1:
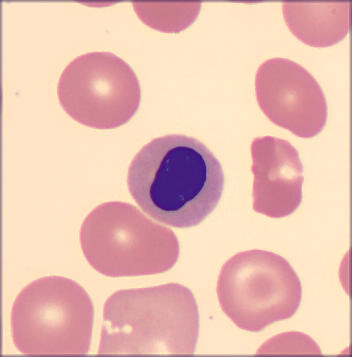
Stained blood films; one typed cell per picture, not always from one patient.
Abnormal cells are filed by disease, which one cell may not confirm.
Erythroblast.
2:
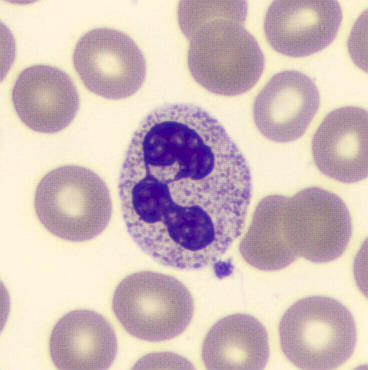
Neutrophil.
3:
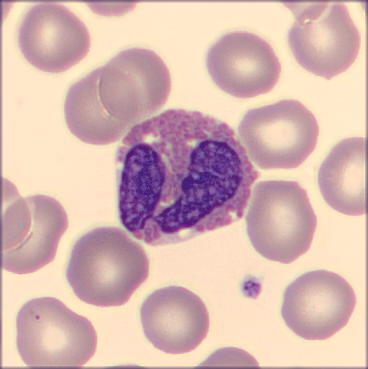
Eosinophil.
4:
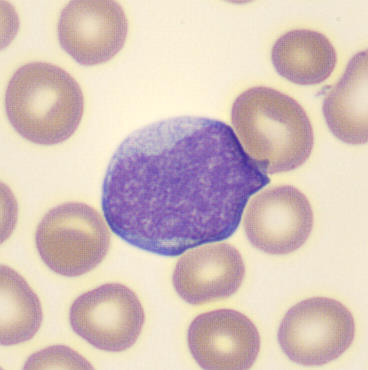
Undifferentiated blast.